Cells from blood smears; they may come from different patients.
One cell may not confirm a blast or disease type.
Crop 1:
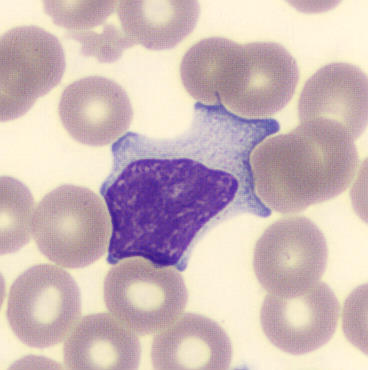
Hyperbasophilic/activated lymphocyte.
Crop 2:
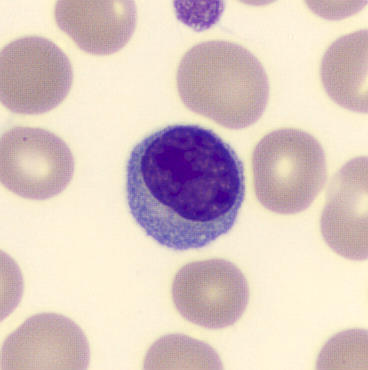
Lymphocyte.
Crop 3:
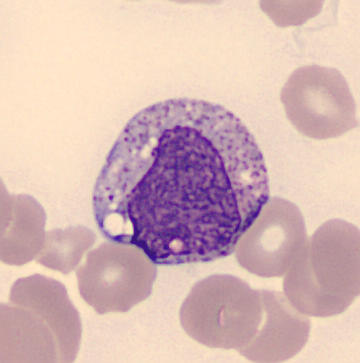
Myelocyte.
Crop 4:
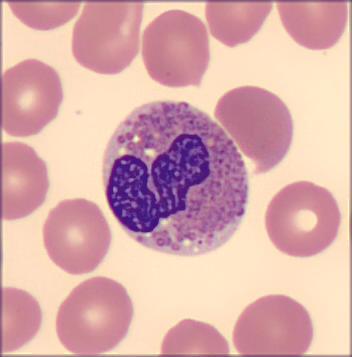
Eosinophil.
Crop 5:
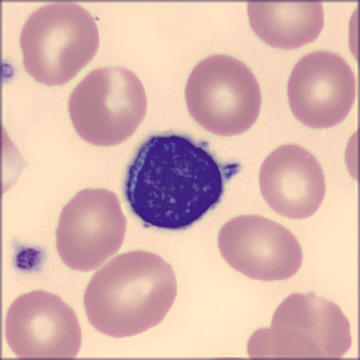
Lymphocyte.
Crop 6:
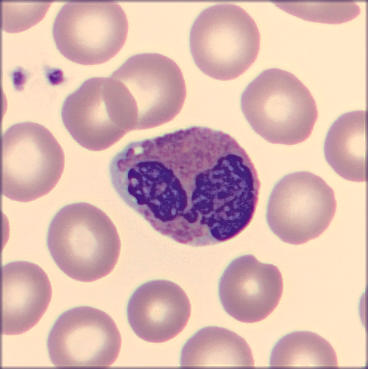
Eosinophil.
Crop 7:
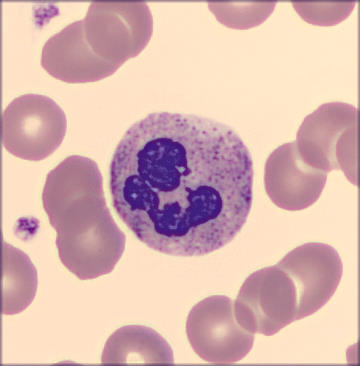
Neutrophil.
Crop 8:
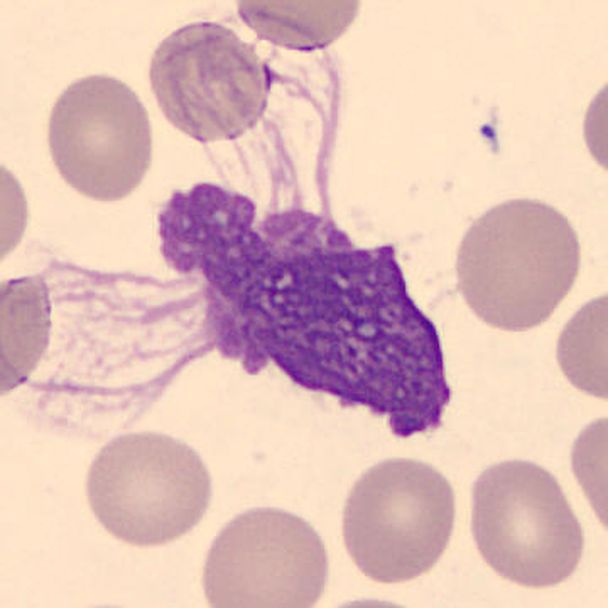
Lysed cell.